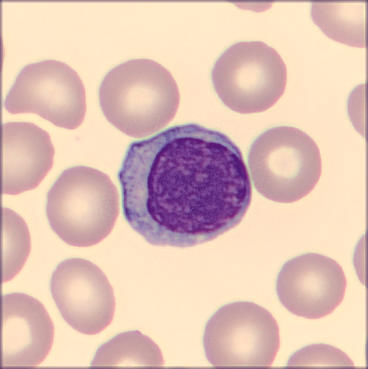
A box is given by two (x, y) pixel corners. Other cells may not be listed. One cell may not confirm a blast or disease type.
Peripheral blood smear.
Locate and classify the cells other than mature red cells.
Lymphocyte: (117, 121)-(253, 250)